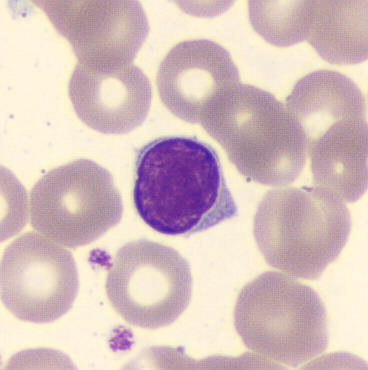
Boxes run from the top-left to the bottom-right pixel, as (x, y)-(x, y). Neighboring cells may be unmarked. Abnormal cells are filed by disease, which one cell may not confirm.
Stained blood film.
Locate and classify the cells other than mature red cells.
Sézary cell: (129, 133)-(236, 238)